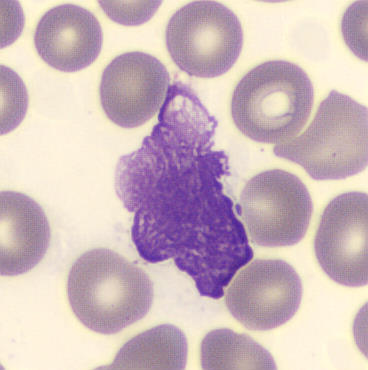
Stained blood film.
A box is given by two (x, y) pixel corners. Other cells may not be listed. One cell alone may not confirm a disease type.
Lysed cell: (113, 84)-(252, 300)